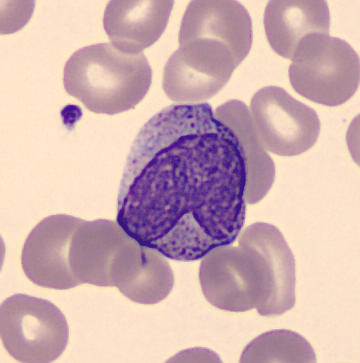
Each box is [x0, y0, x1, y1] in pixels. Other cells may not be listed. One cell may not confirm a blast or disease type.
Peripheral blood smear.
Metamyelocyte: [113, 103, 266, 263]